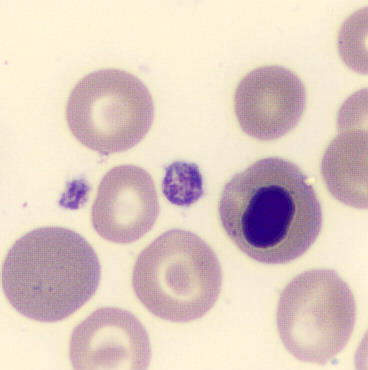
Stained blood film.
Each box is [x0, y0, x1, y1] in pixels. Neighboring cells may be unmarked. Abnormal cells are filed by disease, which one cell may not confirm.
Giant platelet: [147, 132, 251, 244]